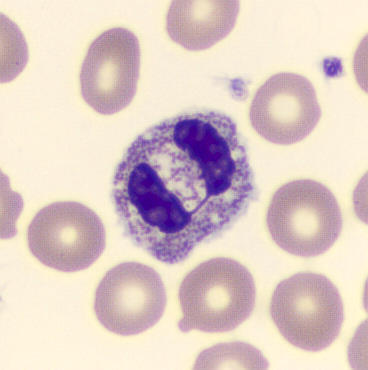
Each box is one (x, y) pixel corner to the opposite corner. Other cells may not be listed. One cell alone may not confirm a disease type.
Blood smear, cell morphology.
Neutrophil: (110, 108) to (258, 266)